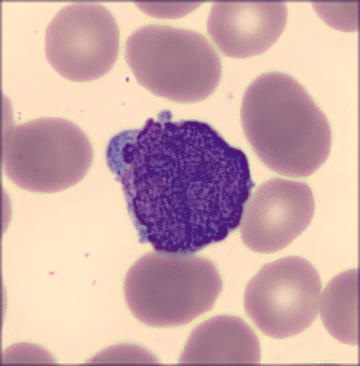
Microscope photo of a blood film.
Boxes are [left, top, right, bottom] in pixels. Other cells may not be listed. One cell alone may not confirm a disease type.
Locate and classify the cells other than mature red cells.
Acute promyelocytic leukemia (AML-M3) cell: [103, 110, 252, 257]